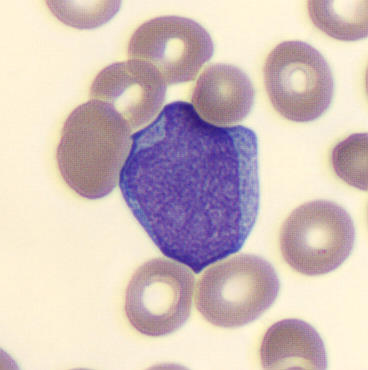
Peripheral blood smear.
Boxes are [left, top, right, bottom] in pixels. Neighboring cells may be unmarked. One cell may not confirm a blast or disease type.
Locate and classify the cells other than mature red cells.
Myeloblast: [114, 99, 266, 275]